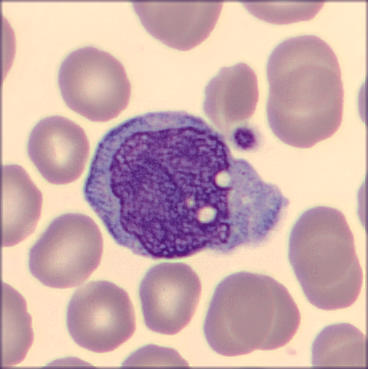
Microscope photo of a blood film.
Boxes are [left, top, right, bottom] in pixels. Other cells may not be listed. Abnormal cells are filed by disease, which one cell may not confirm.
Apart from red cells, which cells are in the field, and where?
Monocyte: [83, 106, 283, 259]